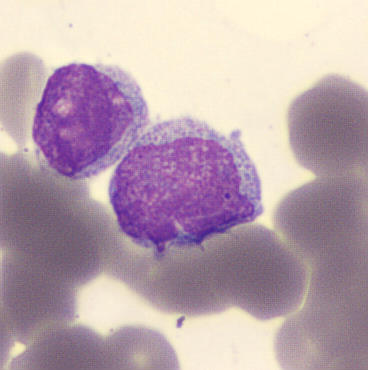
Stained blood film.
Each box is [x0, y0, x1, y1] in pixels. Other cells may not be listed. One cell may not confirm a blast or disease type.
[32, 59, 149, 181]: undifferentiated blast
[109, 114, 262, 250]: undifferentiated blast